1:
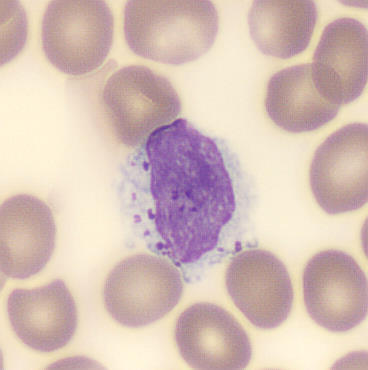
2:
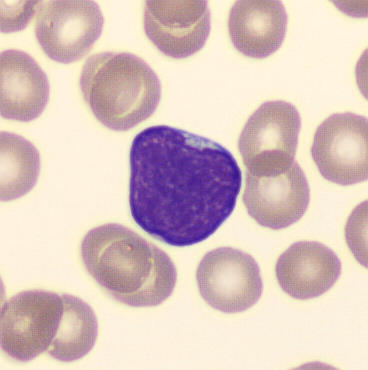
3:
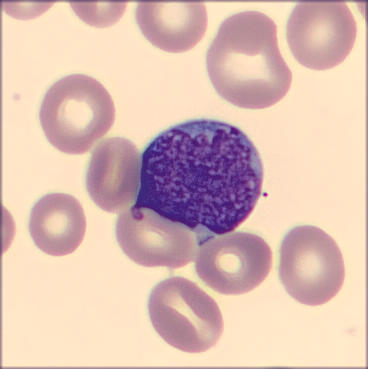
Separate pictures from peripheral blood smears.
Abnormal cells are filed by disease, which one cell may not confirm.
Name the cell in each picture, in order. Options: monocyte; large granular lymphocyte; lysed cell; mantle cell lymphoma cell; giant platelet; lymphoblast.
1: large granular lymphocyte
2: mantle cell lymphoma cell
3: lymphoblast